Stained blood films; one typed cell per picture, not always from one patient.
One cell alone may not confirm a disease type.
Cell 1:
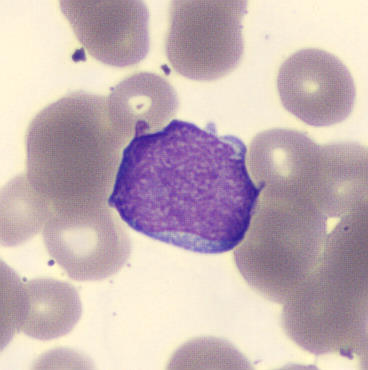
Undifferentiated blast.
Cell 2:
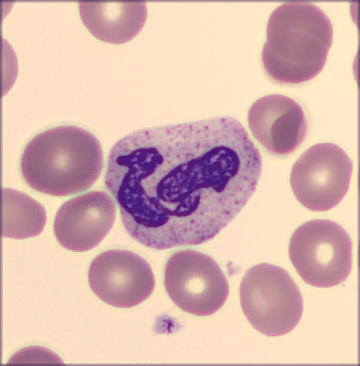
Neutrophil.
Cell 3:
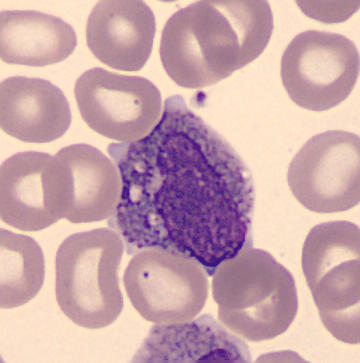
Myelocyte.